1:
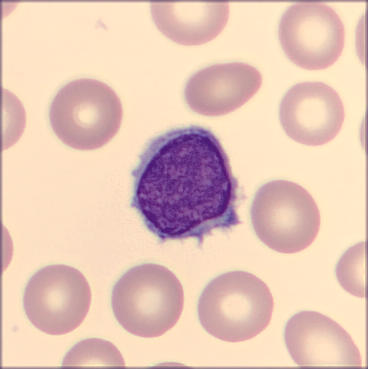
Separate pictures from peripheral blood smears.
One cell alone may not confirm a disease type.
Marginal zone lymphoma cell.
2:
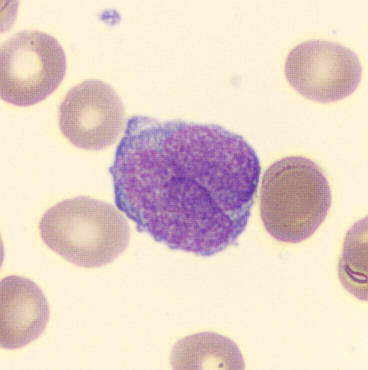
Acute promyelocytic leukemia (AML-M3) cell.